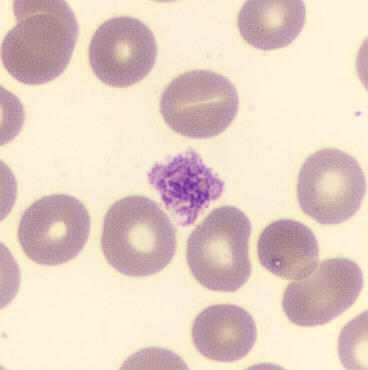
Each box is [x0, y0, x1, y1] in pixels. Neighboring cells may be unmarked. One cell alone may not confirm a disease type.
Microscope photo of a blood film.
Giant platelet: [147, 148, 225, 227]